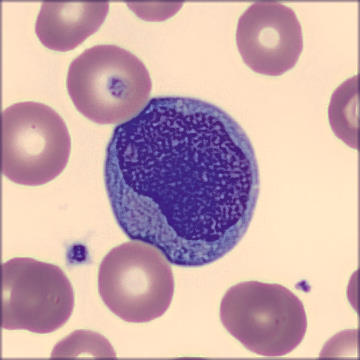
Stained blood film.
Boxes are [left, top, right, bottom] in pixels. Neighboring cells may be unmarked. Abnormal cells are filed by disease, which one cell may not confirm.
Myeloblast: [101, 94, 263, 269]